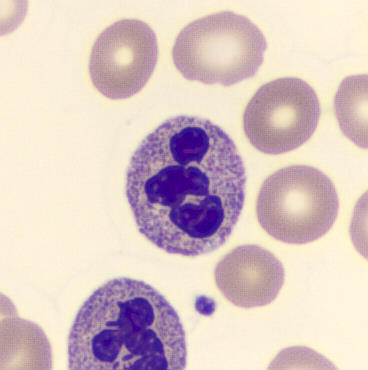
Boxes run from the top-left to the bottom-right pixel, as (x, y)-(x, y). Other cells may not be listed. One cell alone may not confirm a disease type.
Microscope photo of a blood film.
(124, 113)-(248, 259): neutrophil